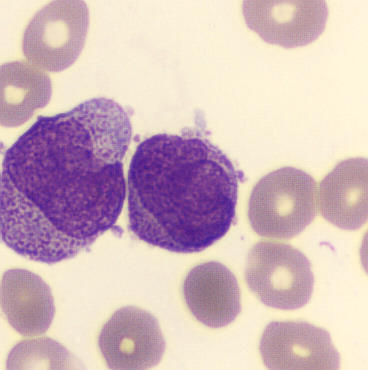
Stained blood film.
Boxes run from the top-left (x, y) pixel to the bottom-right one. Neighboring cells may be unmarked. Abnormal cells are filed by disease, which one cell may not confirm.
(0, 98) to (132, 266): acute promyelocytic leukemia (AML-M3) cell
(126, 127) to (242, 256): acute promyelocytic leukemia (AML-M3) cell